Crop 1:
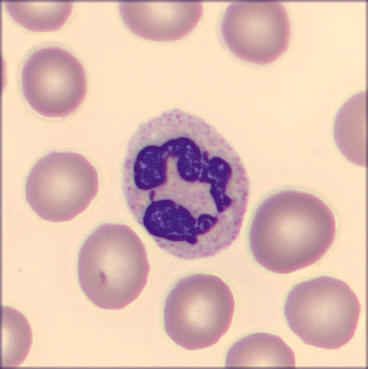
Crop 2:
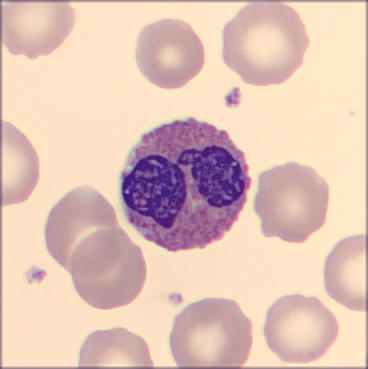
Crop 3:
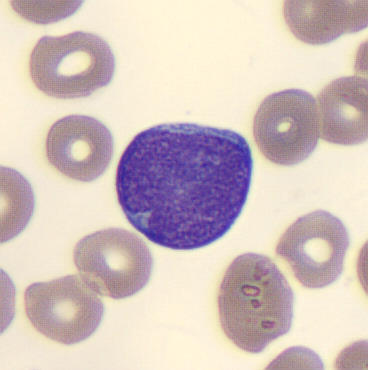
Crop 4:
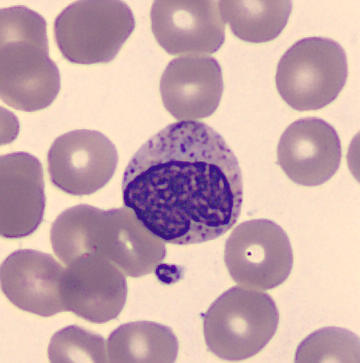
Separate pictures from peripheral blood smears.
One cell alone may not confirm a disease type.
Crop 1: neutrophil
Crop 2: eosinophil
Crop 3: undifferentiated blast
Crop 4: metamyelocyte